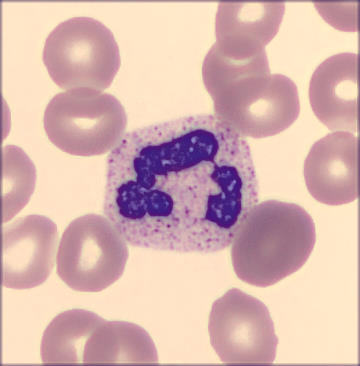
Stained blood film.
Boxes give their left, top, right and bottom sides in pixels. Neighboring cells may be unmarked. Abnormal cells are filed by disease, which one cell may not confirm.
left=102, top=113, right=259, bottom=255: neutrophil